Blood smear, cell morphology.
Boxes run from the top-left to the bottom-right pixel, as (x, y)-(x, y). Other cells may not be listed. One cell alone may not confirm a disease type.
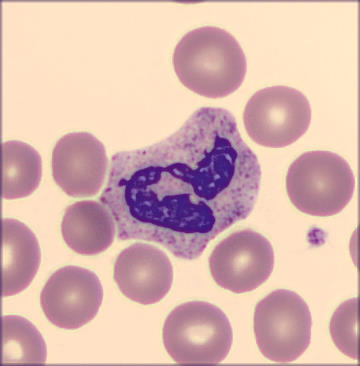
Neutrophil: (101, 107)-(261, 261)